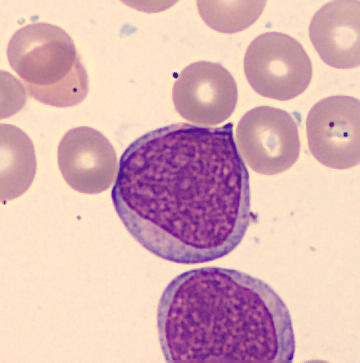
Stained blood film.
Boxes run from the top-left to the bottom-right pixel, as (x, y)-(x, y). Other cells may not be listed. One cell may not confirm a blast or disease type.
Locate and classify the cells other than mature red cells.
Lymphoblast: (109, 121)-(252, 265)
Lymphoblast: (150, 271)-(276, 363)